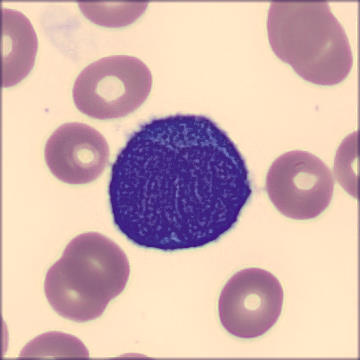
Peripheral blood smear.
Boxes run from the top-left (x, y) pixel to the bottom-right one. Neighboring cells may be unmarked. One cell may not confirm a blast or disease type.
(105, 112) to (252, 254): acute promyelocytic leukemia (AML-M3) cell